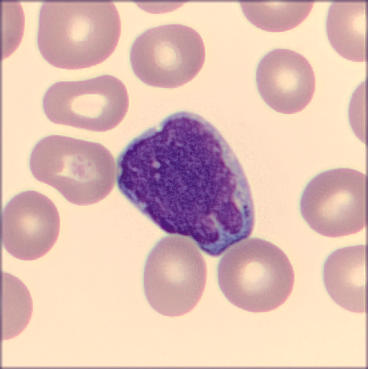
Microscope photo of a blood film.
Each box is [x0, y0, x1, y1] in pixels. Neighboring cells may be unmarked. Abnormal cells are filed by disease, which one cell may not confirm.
Lymphoblast: [114, 108, 256, 257]